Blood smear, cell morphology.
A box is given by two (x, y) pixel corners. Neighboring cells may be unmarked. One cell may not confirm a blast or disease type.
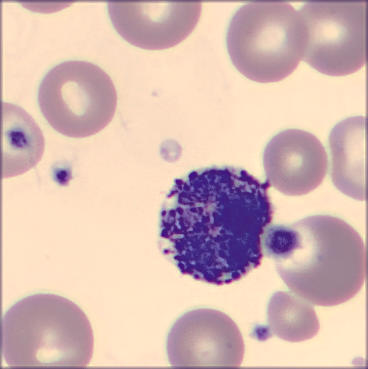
Basophil: (154, 161)-(274, 287)